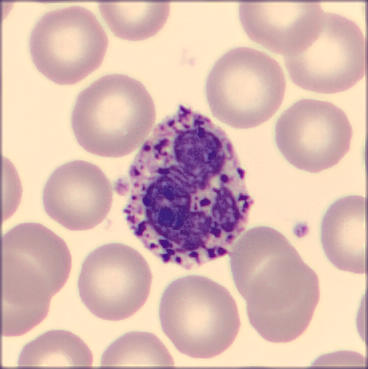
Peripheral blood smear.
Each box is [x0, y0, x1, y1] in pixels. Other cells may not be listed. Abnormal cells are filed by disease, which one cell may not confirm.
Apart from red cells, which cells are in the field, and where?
Basophil: [123, 108, 253, 268]